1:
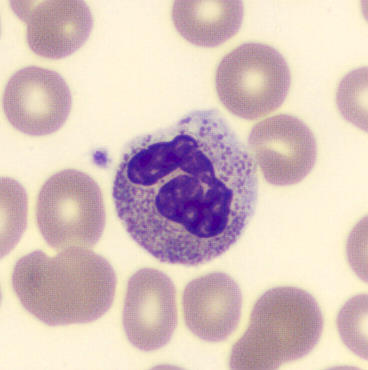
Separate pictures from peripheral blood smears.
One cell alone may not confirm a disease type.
Neutrophil.
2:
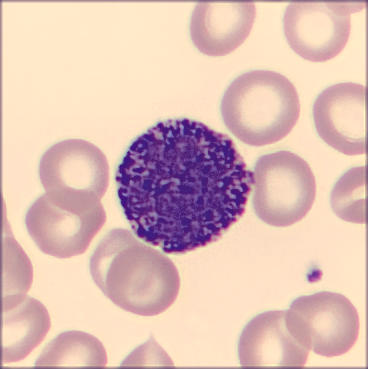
Basophil.
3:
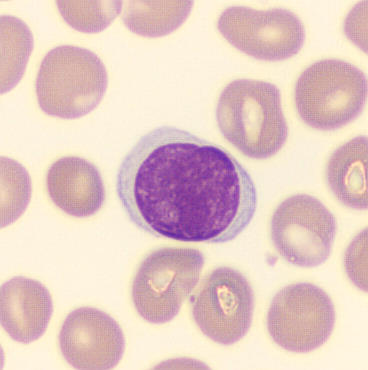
Sézary cell.
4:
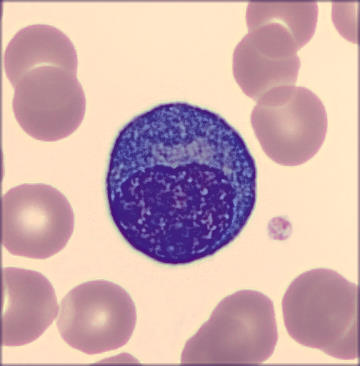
Hyperbasophilic/activated lymphocyte.